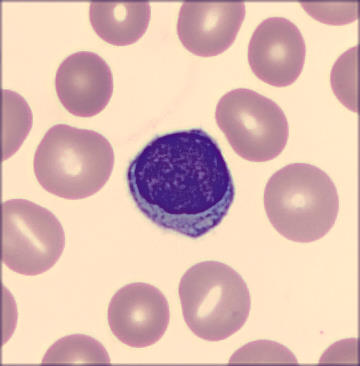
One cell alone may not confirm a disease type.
Stained blood film.
Cell type: lymphocyte.